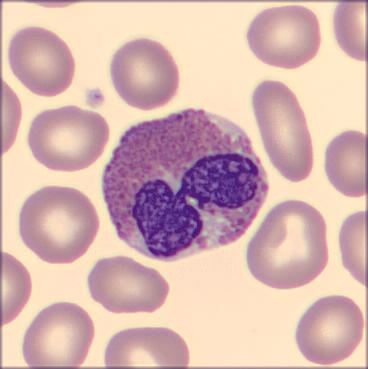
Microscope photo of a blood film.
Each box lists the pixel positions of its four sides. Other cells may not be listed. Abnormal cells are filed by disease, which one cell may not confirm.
Eosinophil: left=100, top=105, right=269, bottom=260